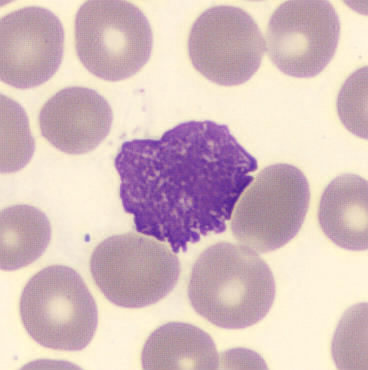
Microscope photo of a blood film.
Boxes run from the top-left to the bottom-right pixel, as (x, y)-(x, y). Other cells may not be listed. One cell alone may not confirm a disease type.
(114, 117)-(256, 252): lysed cell